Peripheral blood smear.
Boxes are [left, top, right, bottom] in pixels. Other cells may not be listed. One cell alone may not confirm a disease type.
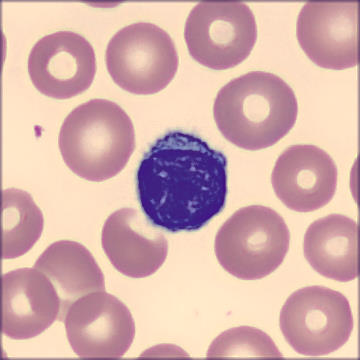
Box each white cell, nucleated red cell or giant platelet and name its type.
Chronic lymphocytic leukemia cell: [135, 127, 229, 233]